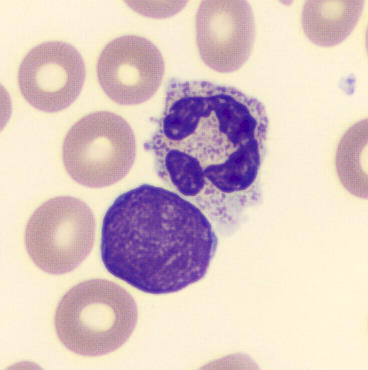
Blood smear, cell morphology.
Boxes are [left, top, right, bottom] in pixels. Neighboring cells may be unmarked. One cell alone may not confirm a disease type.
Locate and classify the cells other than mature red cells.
Mantle cell lymphoma cell: [98, 181, 218, 295]
Neutrophil: [137, 70, 273, 190]